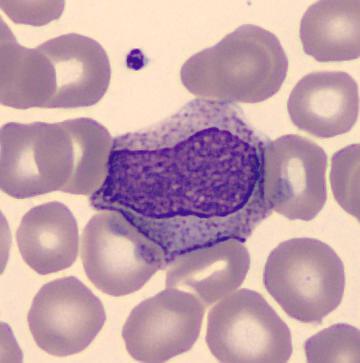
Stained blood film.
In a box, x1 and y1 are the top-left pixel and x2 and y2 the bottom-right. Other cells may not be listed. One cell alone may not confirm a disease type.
Myelocyte: x1=89 y1=97 x2=280 y2=272